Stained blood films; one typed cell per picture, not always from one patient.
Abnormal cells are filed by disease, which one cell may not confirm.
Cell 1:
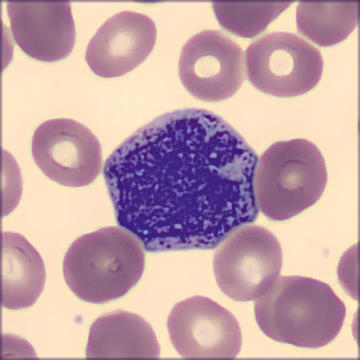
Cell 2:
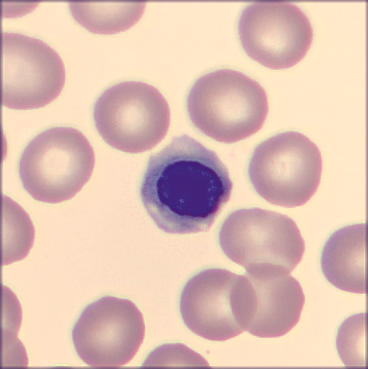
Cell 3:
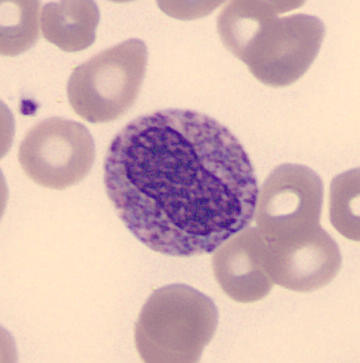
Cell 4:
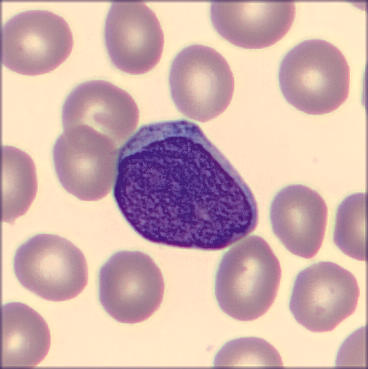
Cell 1: acute promyelocytic leukemia (AML-M3) cell
Cell 2: erythroblast
Cell 3: myelocyte
Cell 4: undifferentiated blast